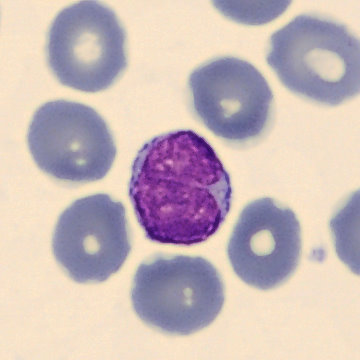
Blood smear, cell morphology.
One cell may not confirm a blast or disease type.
Classified as a chronic lymphocytic leukemia cell.